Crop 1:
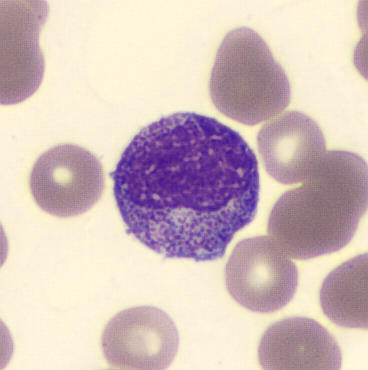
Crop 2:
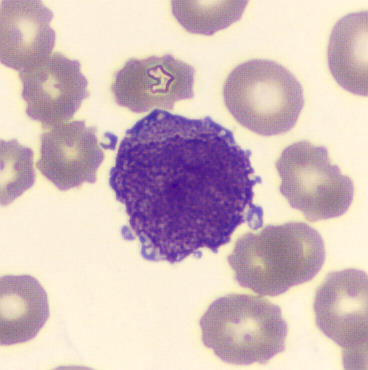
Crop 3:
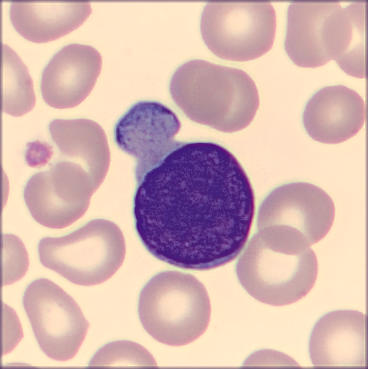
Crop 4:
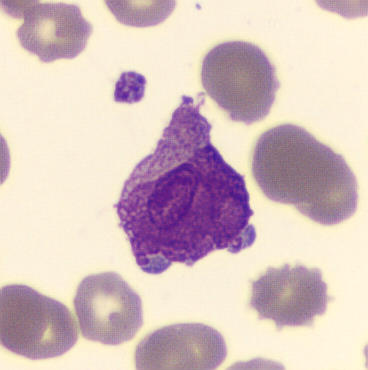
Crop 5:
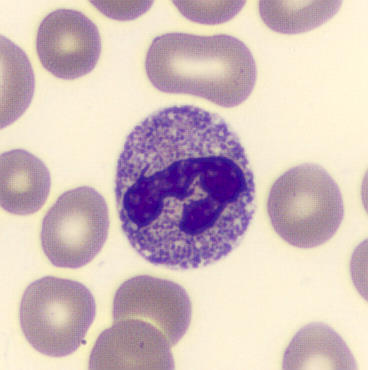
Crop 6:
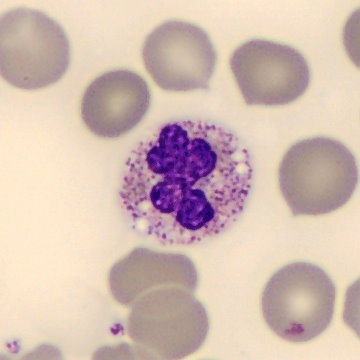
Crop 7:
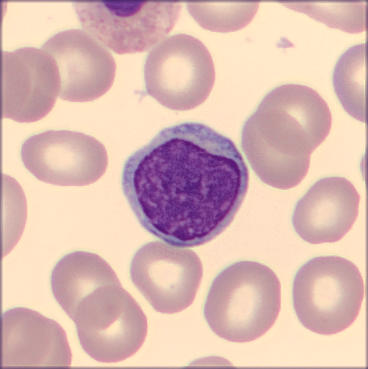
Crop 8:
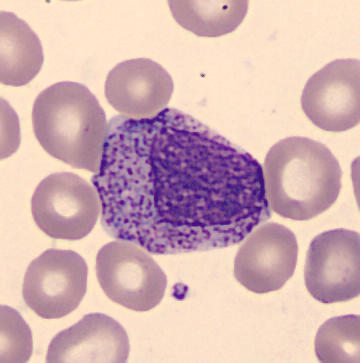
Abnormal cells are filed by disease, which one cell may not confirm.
Stained blood films; one typed cell per picture, not always from one patient.
Crop 1: promyelocyte
Crop 2: acute promyelocytic leukemia (AML-M3) cell
Crop 3: Sézary cell
Crop 4: acute promyelocytic leukemia (AML-M3) cell
Crop 5: neutrophil
Crop 6: neutrophil
Crop 7: lymphocyte
Crop 8: promyelocyte